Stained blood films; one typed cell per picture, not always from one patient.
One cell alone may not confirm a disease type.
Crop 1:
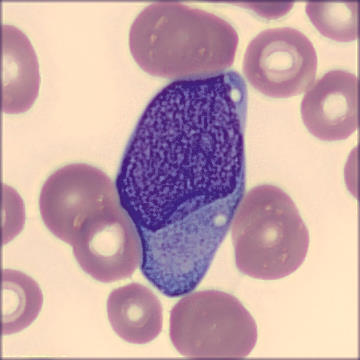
Myeloblast.
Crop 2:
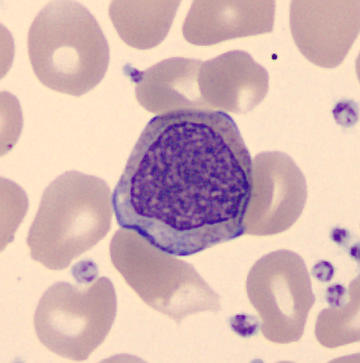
Myelocyte.
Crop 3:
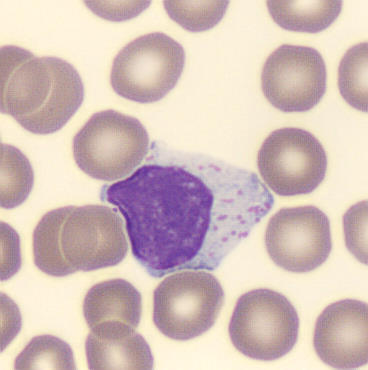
Large granular lymphocyte.